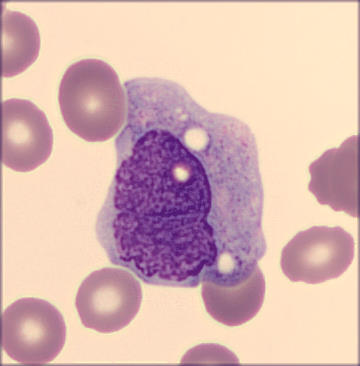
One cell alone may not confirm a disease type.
Stained blood film.
Cell type: monocyte.